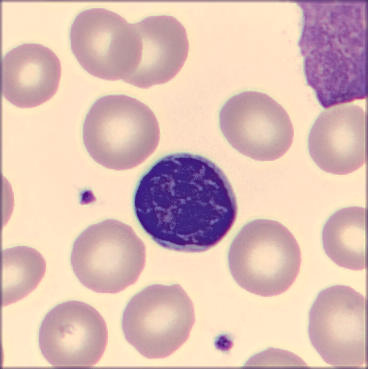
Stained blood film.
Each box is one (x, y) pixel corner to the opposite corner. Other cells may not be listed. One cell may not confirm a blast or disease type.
Chronic lymphocytic leukemia cell: (131, 150) to (238, 253)
Lysed cell: (287, 0) to (367, 113)